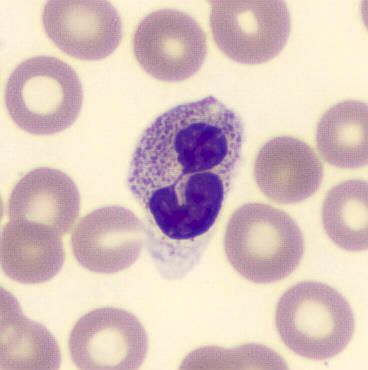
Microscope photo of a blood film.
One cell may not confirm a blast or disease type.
Neutrophil.